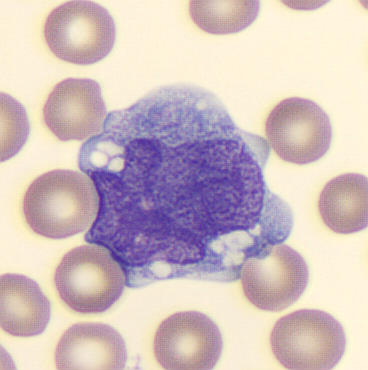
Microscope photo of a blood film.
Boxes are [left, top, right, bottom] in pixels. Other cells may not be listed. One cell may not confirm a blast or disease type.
[76, 81, 290, 293]: monoblast